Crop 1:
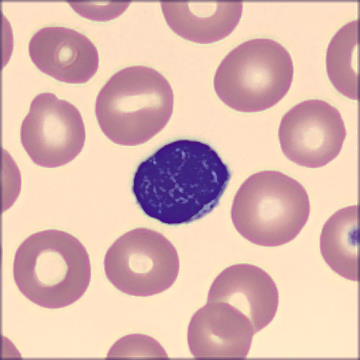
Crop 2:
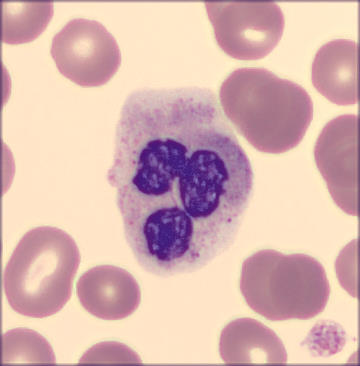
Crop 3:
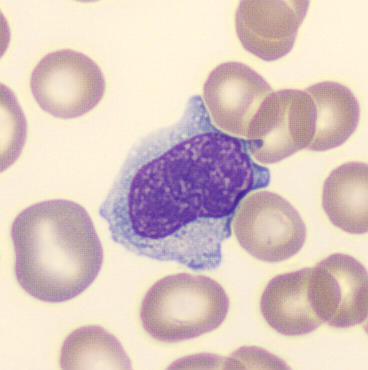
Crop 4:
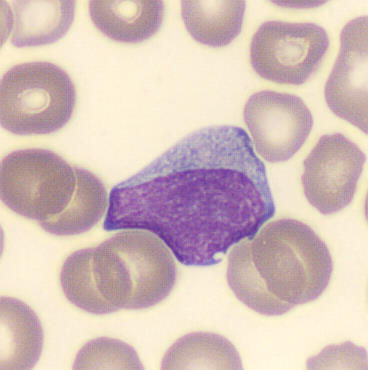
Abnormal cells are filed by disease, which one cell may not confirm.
Separate pictures from peripheral blood smears.
Crop 1: chronic lymphocytic leukemia cell
Crop 2: neutrophil
Crop 3: hyperbasophilic/activated lymphocyte
Crop 4: undifferentiated blast